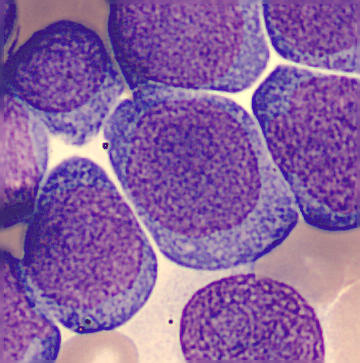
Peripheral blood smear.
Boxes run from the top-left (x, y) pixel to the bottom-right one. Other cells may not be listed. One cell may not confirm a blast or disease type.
3 cells are marked: monoblast (3).
Monoblast: (18, 151) to (151, 300)
Monoblast: (98, 87) to (292, 260)
Monoblast: (247, 61) to (360, 236)